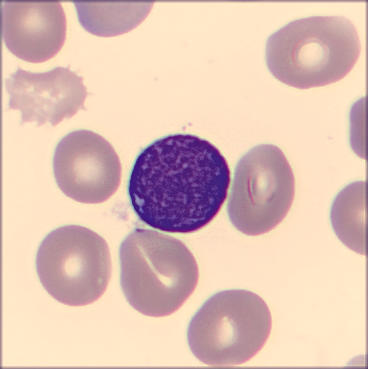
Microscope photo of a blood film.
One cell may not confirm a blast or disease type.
Lymphoblast.